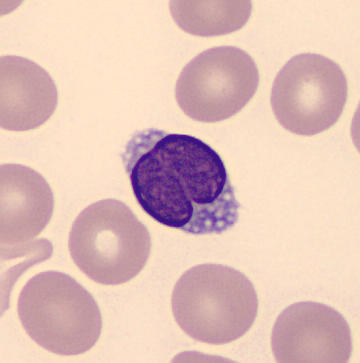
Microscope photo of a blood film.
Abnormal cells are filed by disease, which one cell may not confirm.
Cell type: follicular lymphoma cell.